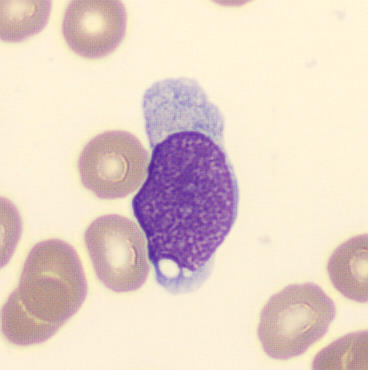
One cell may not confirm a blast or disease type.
Stained blood film.
Cell type: myeloblast.